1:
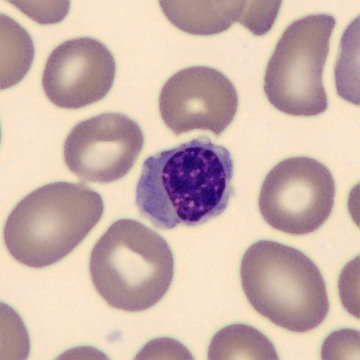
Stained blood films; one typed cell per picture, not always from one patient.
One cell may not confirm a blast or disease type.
Erythroblast.
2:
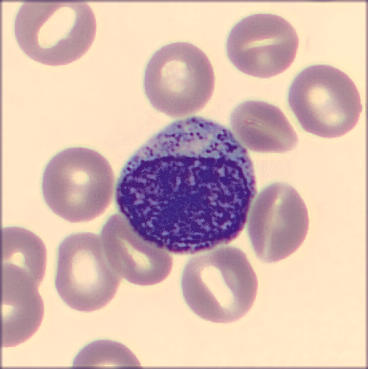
Myelocyte.